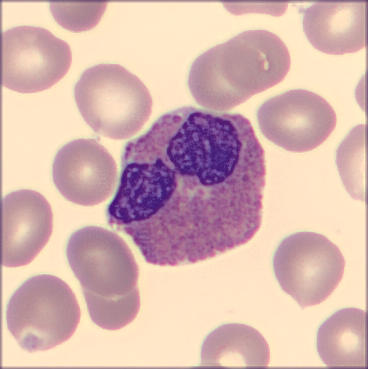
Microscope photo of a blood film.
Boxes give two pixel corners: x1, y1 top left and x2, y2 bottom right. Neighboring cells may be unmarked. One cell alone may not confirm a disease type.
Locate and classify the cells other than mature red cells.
Eosinophil: x1=105 y1=105 x2=267 y2=267